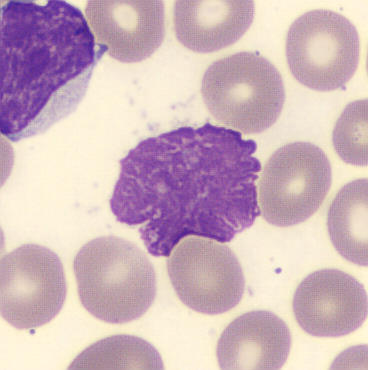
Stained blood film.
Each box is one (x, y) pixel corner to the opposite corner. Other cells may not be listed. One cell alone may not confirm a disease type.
Lysed cell: (108, 119) to (264, 260)